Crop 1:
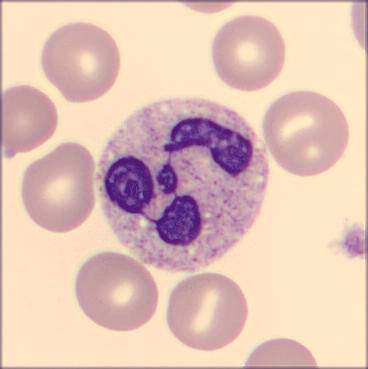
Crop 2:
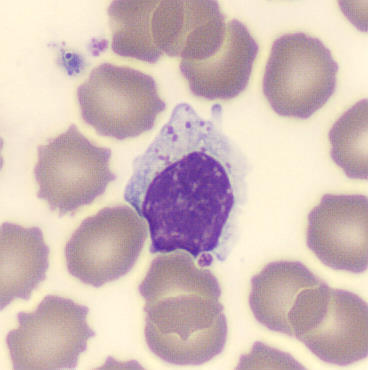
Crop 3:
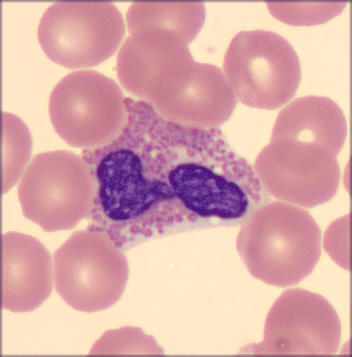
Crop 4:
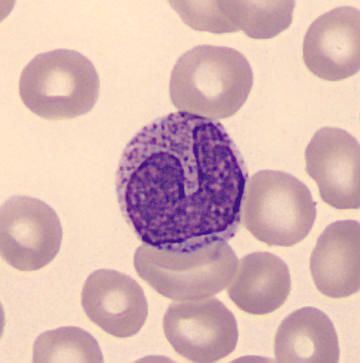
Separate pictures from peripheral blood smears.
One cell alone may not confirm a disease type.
Crop 1: neutrophil
Crop 2: large granular lymphocyte
Crop 3: eosinophil
Crop 4: metamyelocyte